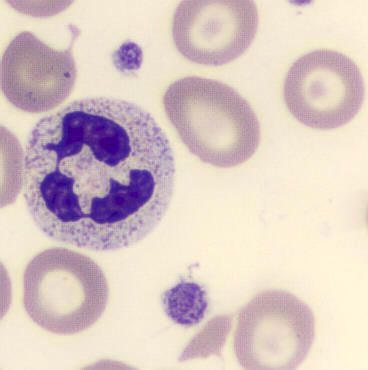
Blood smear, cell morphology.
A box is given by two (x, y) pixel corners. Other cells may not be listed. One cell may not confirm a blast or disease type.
(135, 245)-(290, 370): giant platelet